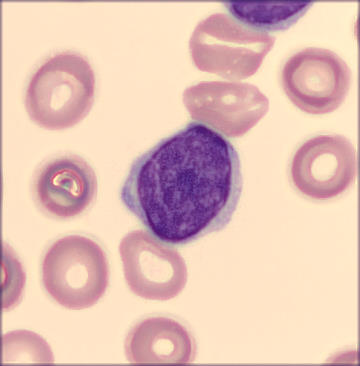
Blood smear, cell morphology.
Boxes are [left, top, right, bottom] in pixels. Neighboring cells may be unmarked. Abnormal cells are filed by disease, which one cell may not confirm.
[121, 121, 245, 246]: chronic lymphocytic leukemia cell